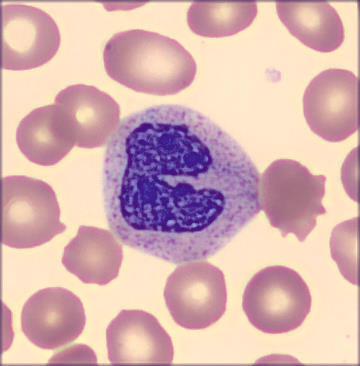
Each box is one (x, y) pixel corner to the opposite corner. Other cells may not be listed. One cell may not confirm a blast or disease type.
Stained blood film.
Metamyelocyte: (99, 103) to (260, 264)